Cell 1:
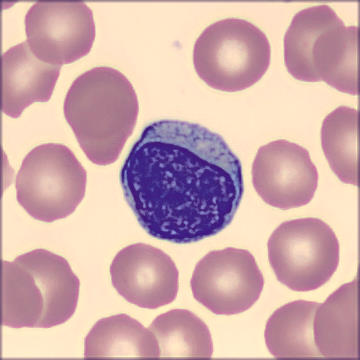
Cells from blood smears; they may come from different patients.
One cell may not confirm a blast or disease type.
Chronic lymphocytic leukemia cell.
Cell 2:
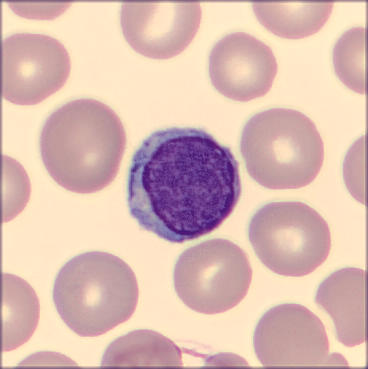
Chronic lymphocytic leukemia cell.